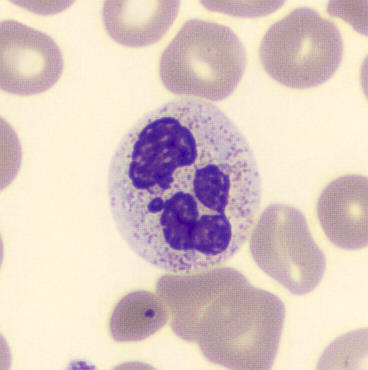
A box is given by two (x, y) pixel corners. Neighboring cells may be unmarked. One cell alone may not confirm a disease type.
Blood smear, cell morphology.
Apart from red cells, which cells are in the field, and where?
Neutrophil: (105, 98)-(262, 274)